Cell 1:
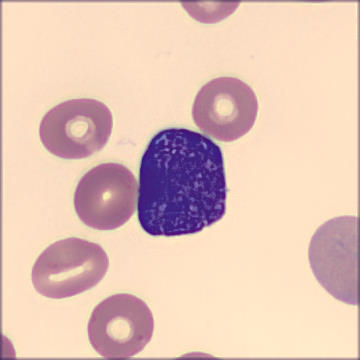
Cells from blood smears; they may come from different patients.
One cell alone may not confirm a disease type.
Lymphoblast.
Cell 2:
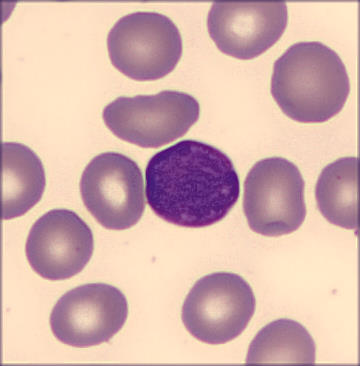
Follicular lymphoma cell.